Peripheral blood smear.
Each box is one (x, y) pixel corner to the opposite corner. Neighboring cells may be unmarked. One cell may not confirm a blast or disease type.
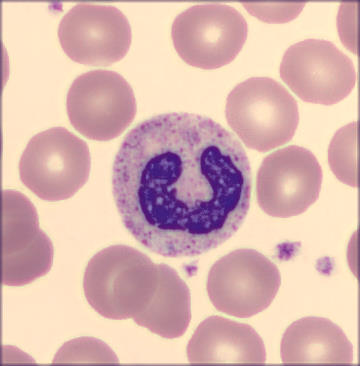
(111, 110) to (253, 259): neutrophil